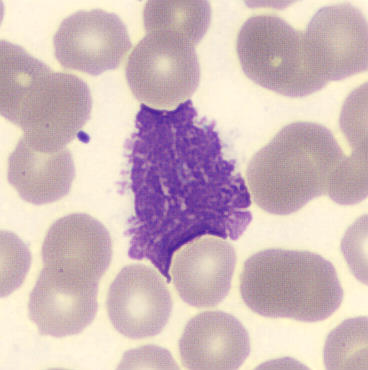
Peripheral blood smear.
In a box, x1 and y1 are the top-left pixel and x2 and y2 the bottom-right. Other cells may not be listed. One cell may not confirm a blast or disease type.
Lysed cell: x1=118 y1=97 x2=253 y2=287